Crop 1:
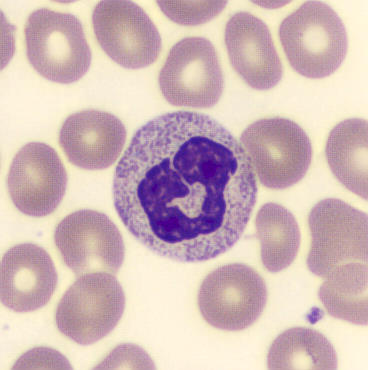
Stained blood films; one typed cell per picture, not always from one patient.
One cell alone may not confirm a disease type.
Neutrophil.
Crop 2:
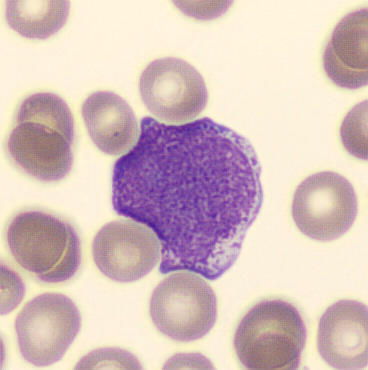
Acute promyelocytic leukemia (AML-M3) cell.